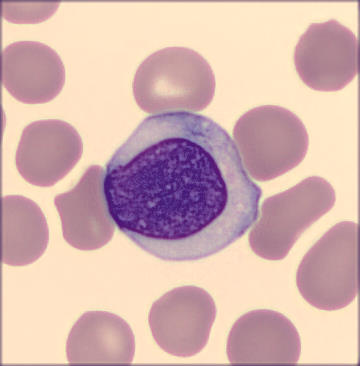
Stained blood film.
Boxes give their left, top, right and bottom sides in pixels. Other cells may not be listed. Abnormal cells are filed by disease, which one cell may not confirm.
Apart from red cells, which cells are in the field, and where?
Hyperbasophilic/activated lymphocyte: left=100, top=111, right=257, bottom=263